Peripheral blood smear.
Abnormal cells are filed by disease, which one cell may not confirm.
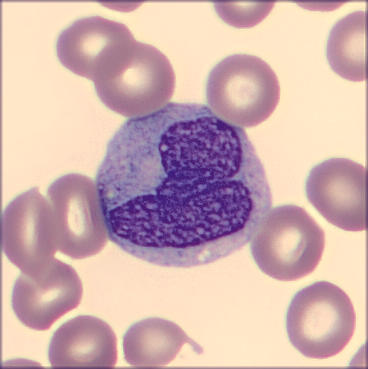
This is a monocyte.